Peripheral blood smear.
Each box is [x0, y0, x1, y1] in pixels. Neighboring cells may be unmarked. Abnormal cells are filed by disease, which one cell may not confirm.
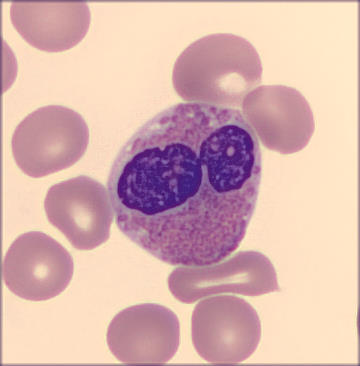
Eosinophil: [106, 101, 265, 267]